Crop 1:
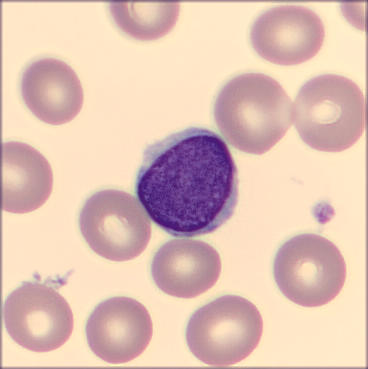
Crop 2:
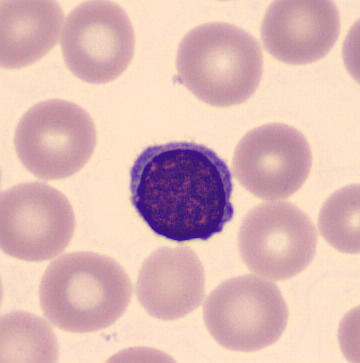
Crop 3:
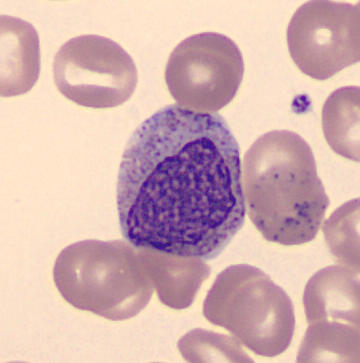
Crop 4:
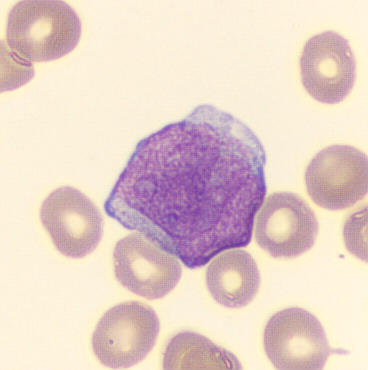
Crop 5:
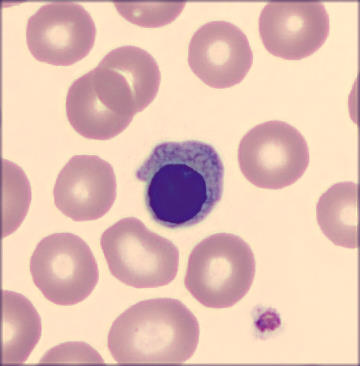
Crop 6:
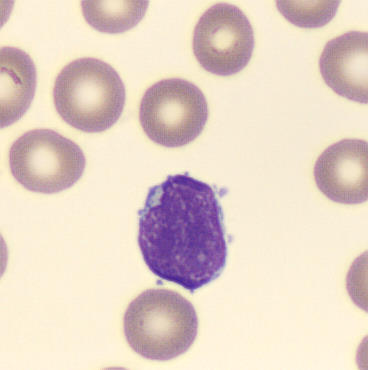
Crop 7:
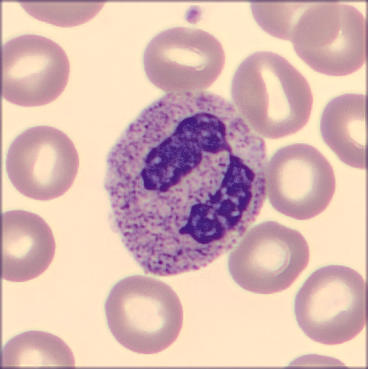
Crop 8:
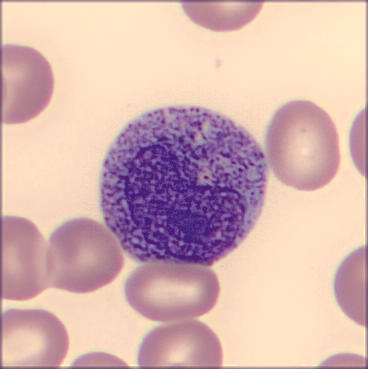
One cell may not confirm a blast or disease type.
Stained blood films; one typed cell per picture, not always from one patient.
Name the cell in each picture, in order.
Crop 1: lymphocyte
Crop 2: chronic lymphocytic leukemia cell
Crop 3: myelocyte
Crop 4: acute promyelocytic leukemia (AML-M3) cell
Crop 5: erythroblast
Crop 6: lymphoblast
Crop 7: neutrophil
Crop 8: myelocyte